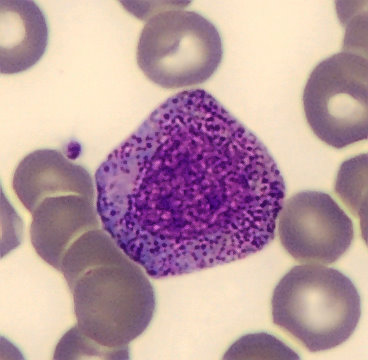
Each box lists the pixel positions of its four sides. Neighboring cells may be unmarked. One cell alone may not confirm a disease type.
Microscope photo of a blood film.
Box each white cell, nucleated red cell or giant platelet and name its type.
Promyelocyte: left=94, top=85, right=286, bottom=280